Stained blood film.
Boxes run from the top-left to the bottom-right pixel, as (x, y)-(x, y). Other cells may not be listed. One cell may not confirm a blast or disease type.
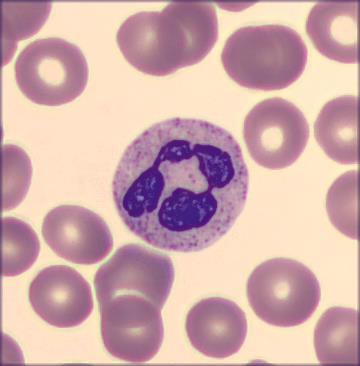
Neutrophil: (110, 116)-(251, 256)